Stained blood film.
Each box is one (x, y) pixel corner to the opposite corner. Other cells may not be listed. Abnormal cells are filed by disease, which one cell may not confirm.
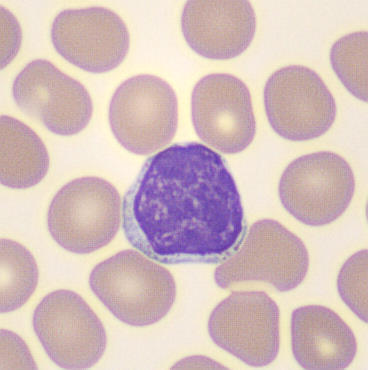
Chronic lymphocytic leukemia cell: (122, 139) to (248, 267)